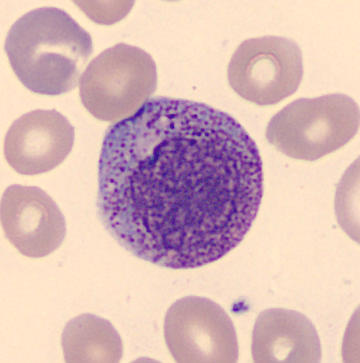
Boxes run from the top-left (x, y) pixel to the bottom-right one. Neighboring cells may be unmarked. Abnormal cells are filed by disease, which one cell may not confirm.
Blood smear, cell morphology.
Promyelocyte: (94, 94) to (265, 272)